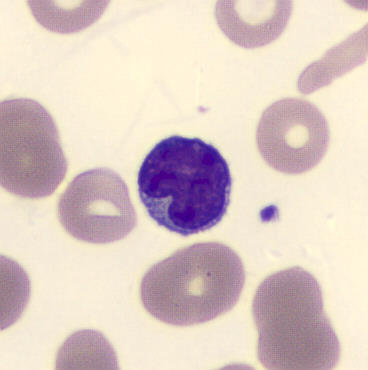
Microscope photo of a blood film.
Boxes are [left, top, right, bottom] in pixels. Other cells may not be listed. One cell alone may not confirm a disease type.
[135, 132, 233, 238]: lymphocyte